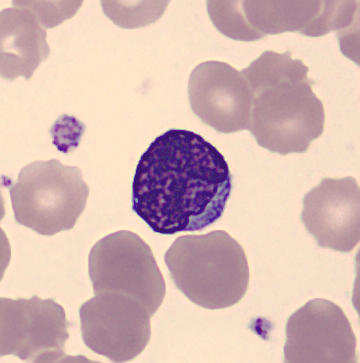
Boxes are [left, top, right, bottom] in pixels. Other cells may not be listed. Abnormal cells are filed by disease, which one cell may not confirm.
Peripheral blood smear.
Sézary cell: [128, 126, 234, 236]